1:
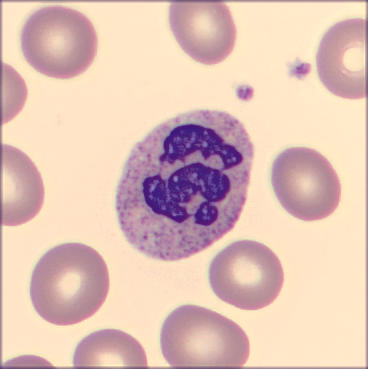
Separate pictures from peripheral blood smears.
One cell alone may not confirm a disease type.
Neutrophil.
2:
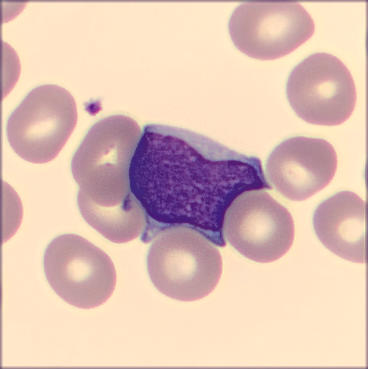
Chronic lymphocytic leukemia cell.
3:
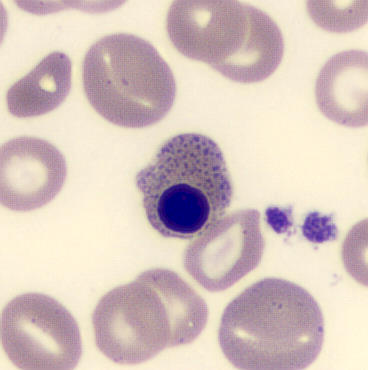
Erythroblast.
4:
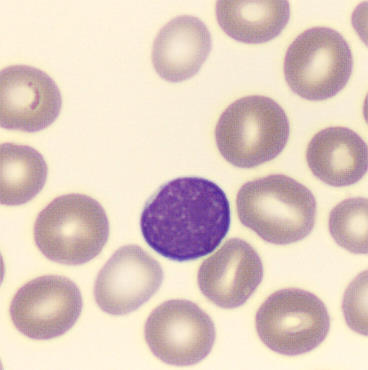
Follicular lymphoma cell.